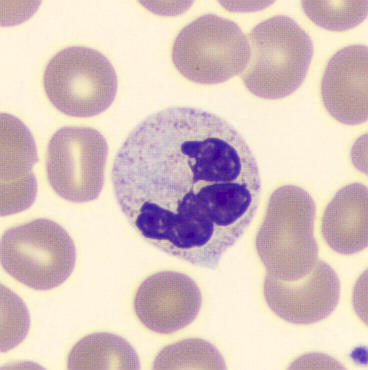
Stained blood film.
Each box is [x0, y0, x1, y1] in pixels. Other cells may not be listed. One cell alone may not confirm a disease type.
[111, 105, 263, 269]: neutrophil